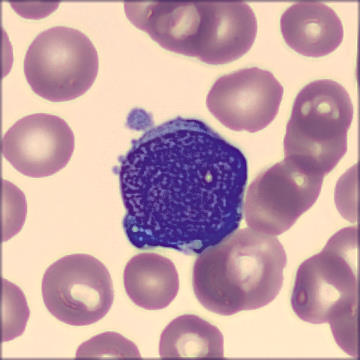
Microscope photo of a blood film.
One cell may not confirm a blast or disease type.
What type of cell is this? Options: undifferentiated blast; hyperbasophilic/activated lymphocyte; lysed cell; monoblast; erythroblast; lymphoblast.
Lymphoblast.